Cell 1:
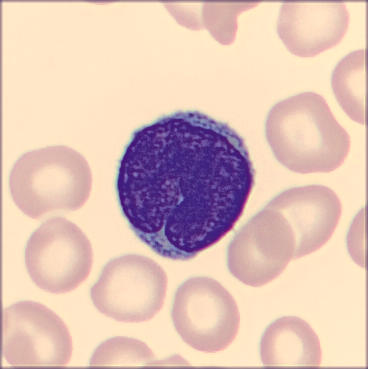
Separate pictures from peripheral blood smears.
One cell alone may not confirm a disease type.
Sézary cell.
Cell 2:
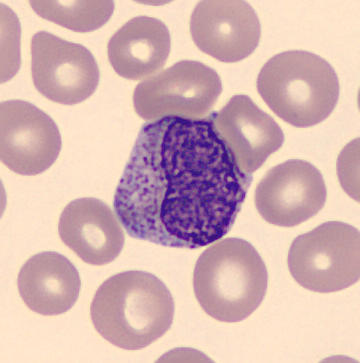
Myelocyte.
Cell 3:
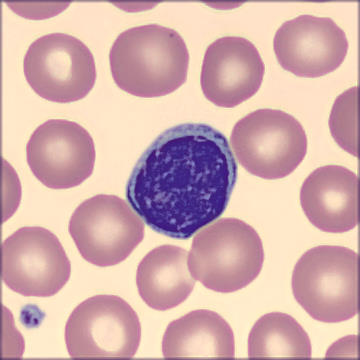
Chronic lymphocytic leukemia cell.
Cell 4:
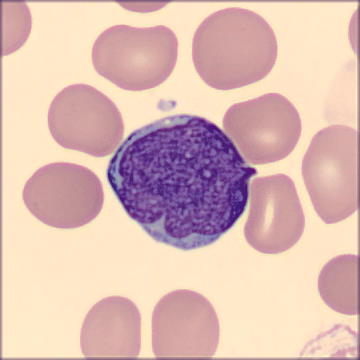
Undifferentiated blast.